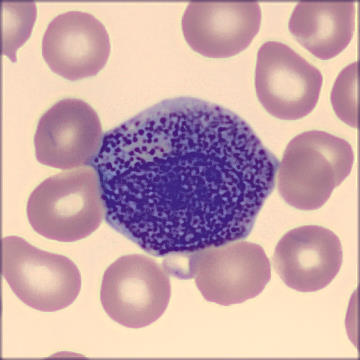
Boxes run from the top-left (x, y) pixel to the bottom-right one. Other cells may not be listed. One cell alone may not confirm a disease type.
Stained blood film.
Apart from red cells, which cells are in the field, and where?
Promyelocyte: (91, 93) to (277, 277)